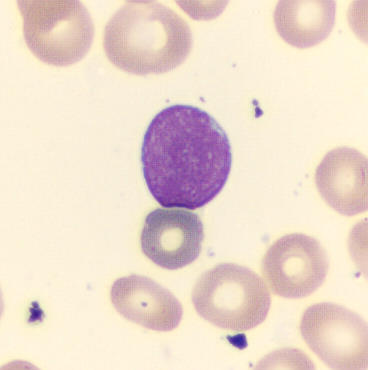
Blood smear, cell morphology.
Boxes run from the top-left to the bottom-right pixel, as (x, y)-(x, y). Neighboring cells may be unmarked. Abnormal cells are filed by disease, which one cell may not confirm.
Lymphoblast: (138, 101)-(234, 210)